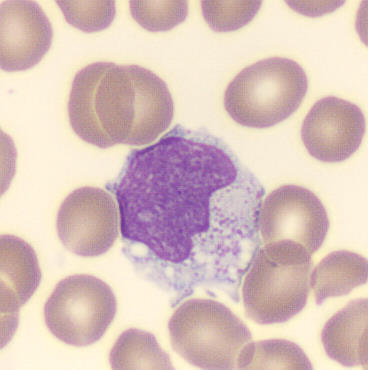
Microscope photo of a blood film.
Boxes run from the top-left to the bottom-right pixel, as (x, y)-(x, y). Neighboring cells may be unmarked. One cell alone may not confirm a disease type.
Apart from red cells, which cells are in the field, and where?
Large granular lymphocyte: (108, 123)-(266, 304)